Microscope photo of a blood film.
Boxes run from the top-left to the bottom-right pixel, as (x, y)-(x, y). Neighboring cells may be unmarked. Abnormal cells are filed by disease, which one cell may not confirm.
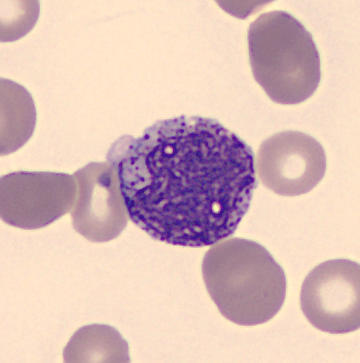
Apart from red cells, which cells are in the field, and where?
Myelocyte: (110, 112)-(257, 250)